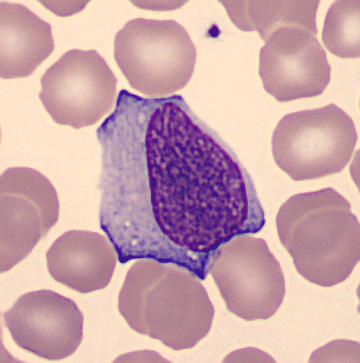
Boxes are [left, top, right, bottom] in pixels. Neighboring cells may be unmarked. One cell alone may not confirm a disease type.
Blood smear, cell morphology.
Hyperbasophilic/activated lymphocyte: [93, 84, 259, 283]